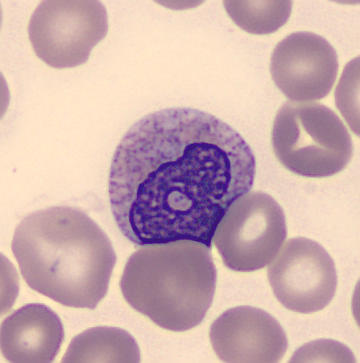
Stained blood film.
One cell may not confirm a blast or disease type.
This is a metamyelocyte.